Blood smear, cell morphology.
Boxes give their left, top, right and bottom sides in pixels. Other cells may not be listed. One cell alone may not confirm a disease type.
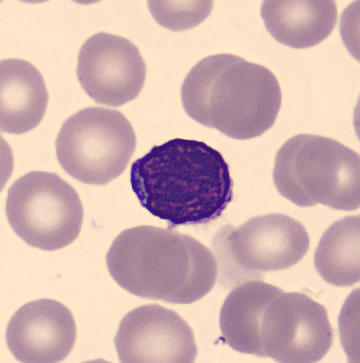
Lymphocyte or Sézary cell (labeled differently on repeated readings): left=128, top=135, right=233, bottom=226